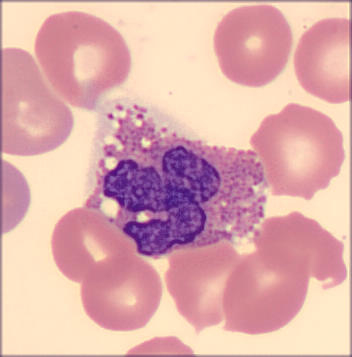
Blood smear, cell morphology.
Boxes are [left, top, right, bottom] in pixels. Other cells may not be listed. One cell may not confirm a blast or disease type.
Eosinophil: [83, 98, 266, 262]